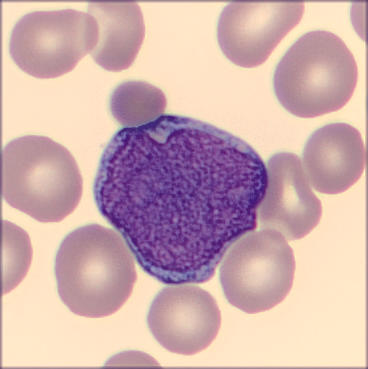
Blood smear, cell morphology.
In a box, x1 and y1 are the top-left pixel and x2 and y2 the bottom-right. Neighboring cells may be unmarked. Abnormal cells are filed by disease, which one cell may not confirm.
Myeloblast: x1=91 y1=109 x2=267 y2=284